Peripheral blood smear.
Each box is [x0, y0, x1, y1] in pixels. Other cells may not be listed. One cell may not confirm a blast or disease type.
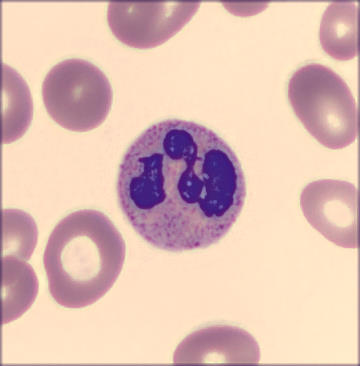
Neutrophil: [114, 117, 247, 254]